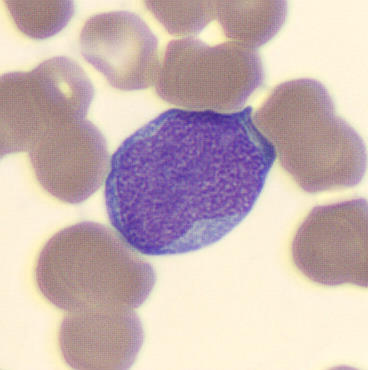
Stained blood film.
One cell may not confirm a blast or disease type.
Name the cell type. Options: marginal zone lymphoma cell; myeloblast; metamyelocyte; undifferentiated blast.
Undifferentiated blast.